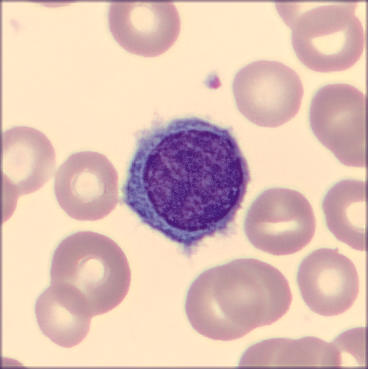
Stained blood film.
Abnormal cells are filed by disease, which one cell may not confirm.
Classified as a marginal zone lymphoma cell.